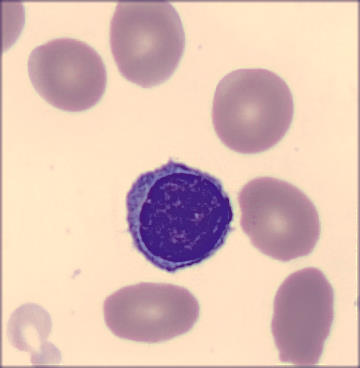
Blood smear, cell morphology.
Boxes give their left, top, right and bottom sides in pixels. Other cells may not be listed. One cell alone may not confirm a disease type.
left=125, top=157, right=233, bottom=273: lymphocyte